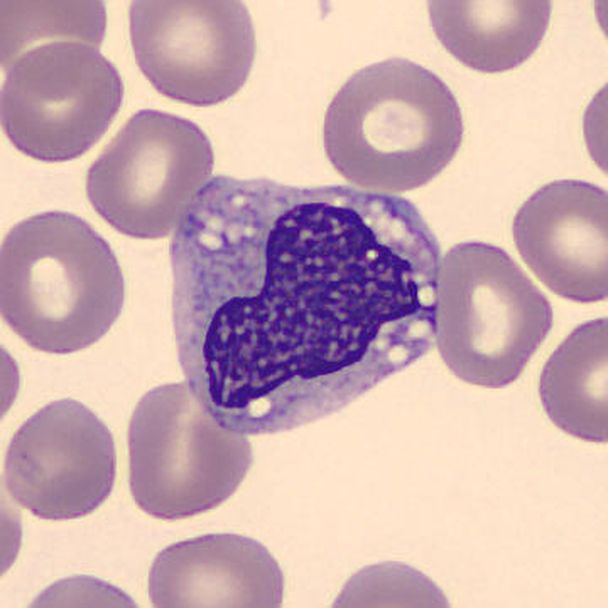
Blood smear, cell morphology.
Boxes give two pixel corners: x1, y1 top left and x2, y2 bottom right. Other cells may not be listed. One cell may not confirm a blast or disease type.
x1=170 y1=173 x2=441 y2=436: monocyte